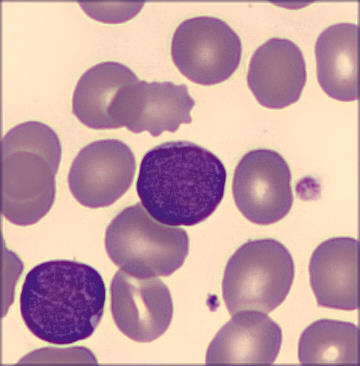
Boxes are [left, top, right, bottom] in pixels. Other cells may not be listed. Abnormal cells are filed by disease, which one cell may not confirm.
Peripheral blood smear.
Follicular lymphoma cell: [18, 258, 106, 343]
Follicular lymphoma cell: [136, 138, 226, 225]